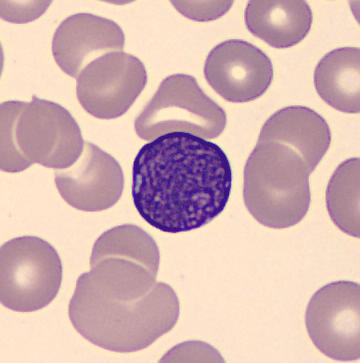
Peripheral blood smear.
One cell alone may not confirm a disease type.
The cell is a lymphoblast.